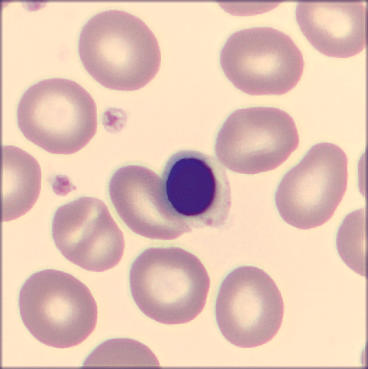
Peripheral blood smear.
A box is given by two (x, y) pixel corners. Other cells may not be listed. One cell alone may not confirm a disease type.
(155, 148)-(228, 234): erythroblast